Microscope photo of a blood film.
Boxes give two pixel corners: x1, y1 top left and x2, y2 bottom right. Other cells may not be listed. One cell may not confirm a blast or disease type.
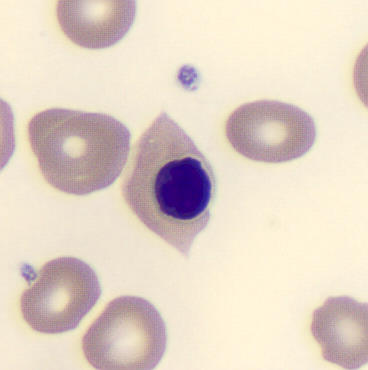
Erythroblast: x1=124 y1=113 x2=217 y2=256